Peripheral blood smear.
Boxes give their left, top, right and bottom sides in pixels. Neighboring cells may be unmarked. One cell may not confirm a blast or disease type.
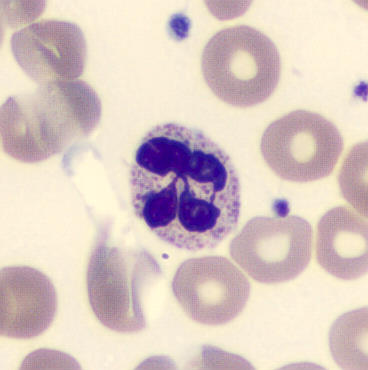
Neutrophil: left=128, top=119, right=243, bottom=252